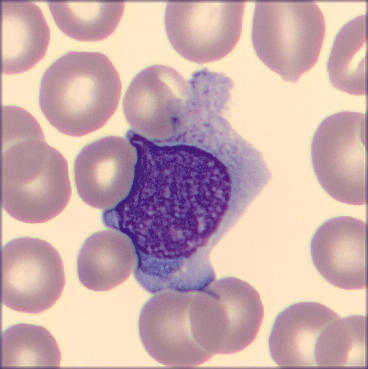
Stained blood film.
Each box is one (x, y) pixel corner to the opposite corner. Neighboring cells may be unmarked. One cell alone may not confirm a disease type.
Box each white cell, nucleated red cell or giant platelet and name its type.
Hyperbasophilic/activated lymphocyte: (102, 109) to (267, 293)